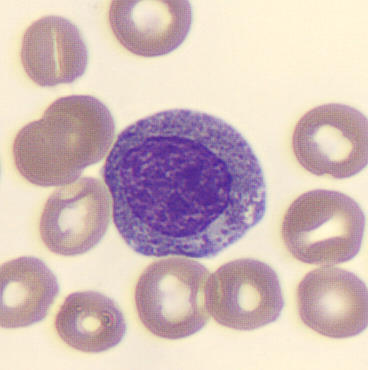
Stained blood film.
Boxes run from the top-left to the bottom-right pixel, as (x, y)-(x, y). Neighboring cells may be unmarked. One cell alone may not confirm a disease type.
Myelocyte: (101, 103)-(270, 262)